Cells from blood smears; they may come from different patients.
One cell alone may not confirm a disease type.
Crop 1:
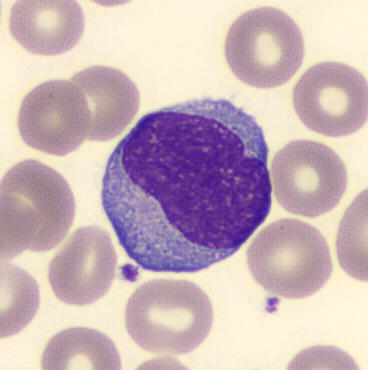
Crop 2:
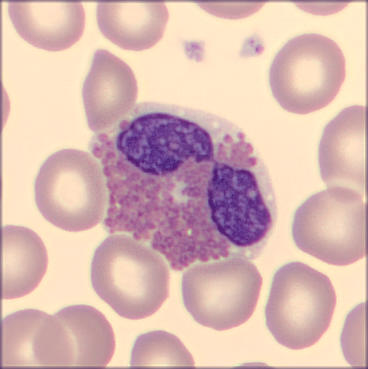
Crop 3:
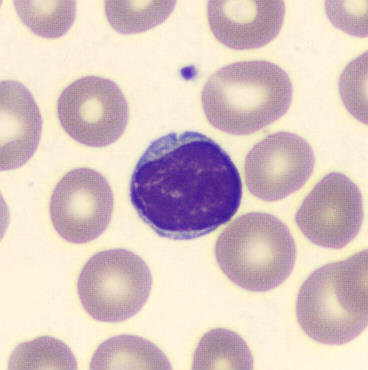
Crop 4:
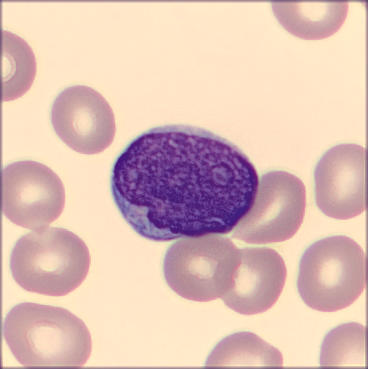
Crop 1: hyperbasophilic/activated lymphocyte
Crop 2: eosinophil
Crop 3: chronic lymphocytic leukemia cell
Crop 4: lymphoblast